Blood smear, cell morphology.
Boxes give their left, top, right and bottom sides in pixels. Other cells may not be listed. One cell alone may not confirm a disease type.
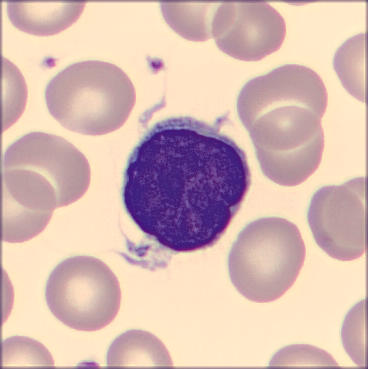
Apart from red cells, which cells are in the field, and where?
Sézary cell: left=117, top=115, right=250, bottom=265